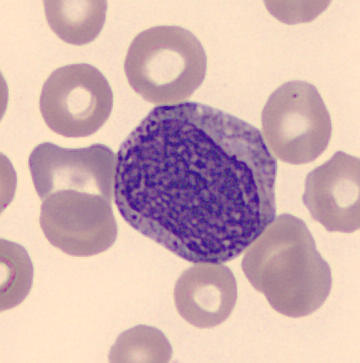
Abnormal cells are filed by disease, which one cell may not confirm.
Microscope photo of a blood film.
The cell is a myelocyte.